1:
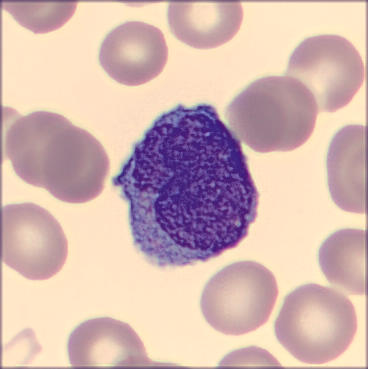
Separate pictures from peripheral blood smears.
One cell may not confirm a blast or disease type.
Acute promyelocytic leukemia (AML-M3) cell.
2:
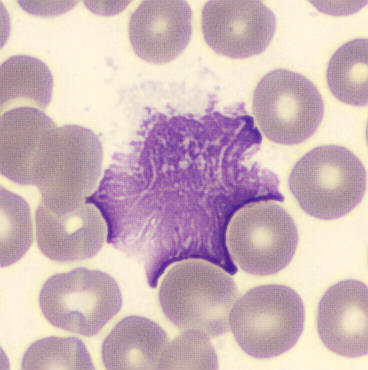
Lysed cell.
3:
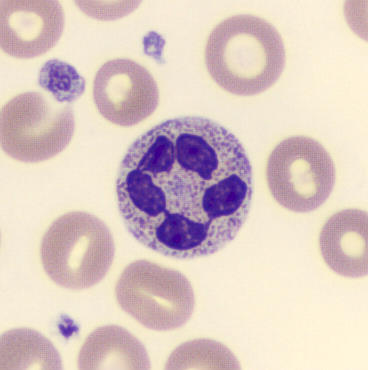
Neutrophil.
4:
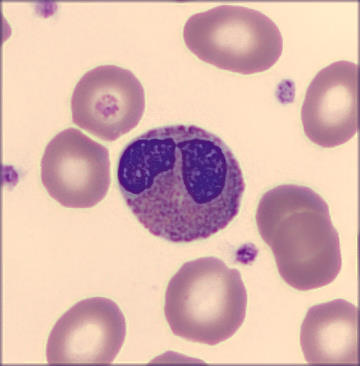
Eosinophil.
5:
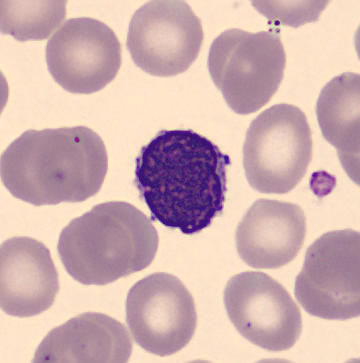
Lymphocyte or Sézary cell (labeled differently on repeated readings).
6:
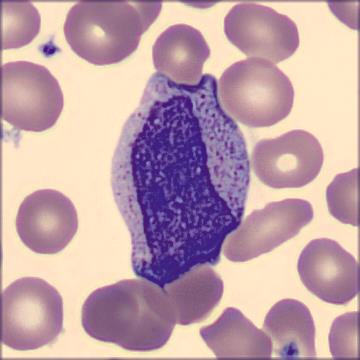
Acute promyelocytic leukemia (AML-M3) cell.